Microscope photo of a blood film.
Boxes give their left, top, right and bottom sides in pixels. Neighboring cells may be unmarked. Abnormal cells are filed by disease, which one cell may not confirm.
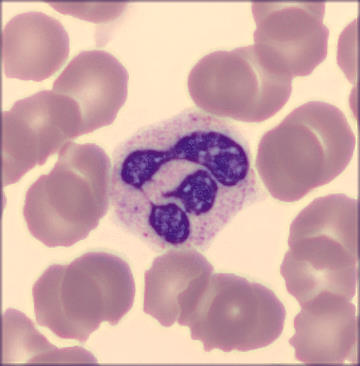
Neutrophil: left=109, top=107, right=254, bottom=251